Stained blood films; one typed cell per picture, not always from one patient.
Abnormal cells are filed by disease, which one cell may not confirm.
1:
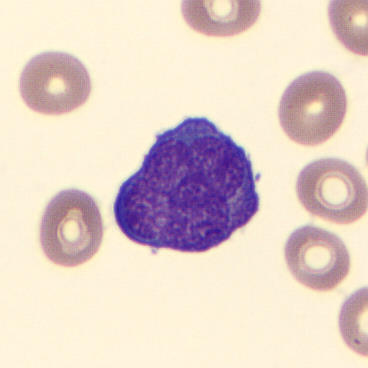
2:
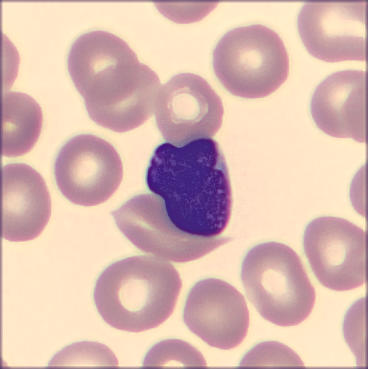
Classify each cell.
1: acute promyelocytic leukemia (AML-M3) cell
2: follicular lymphoma cell